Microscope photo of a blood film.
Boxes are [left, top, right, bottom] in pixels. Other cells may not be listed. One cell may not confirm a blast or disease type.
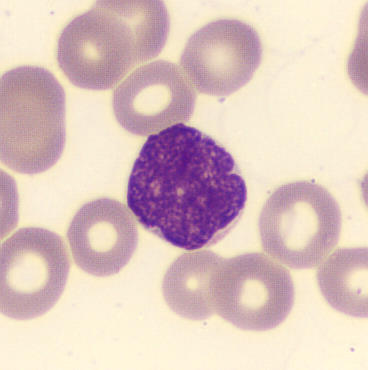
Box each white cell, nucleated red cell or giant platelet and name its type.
Myeloblast or undifferentiated blast (labeled differently on repeated readings): [124, 121, 249, 251]